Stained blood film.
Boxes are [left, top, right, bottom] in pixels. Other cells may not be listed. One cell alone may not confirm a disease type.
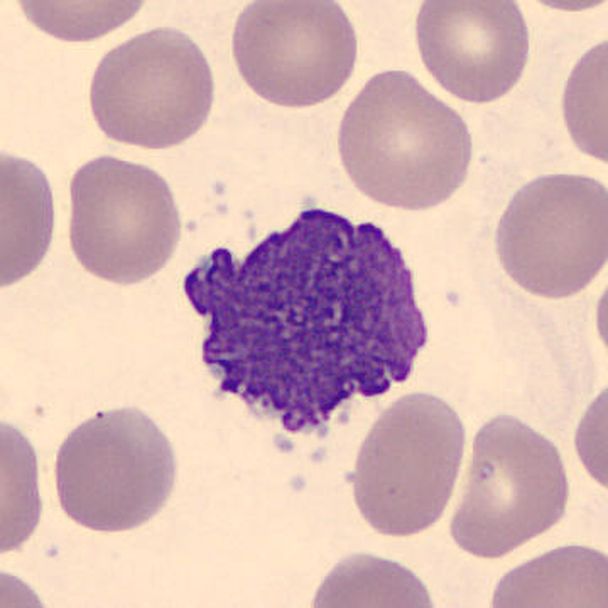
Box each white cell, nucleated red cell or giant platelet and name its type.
Lysed cell: [184, 205, 427, 434]